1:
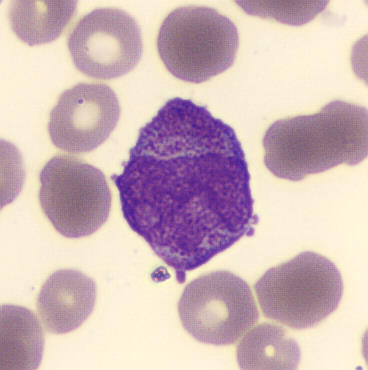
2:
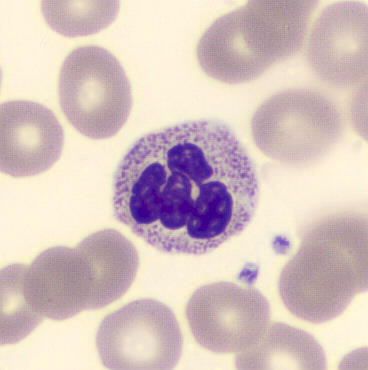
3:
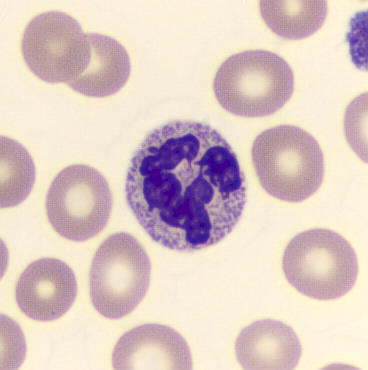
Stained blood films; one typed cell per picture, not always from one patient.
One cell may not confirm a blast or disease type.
1: acute promyelocytic leukemia (AML-M3) cell
2: neutrophil
3: neutrophil